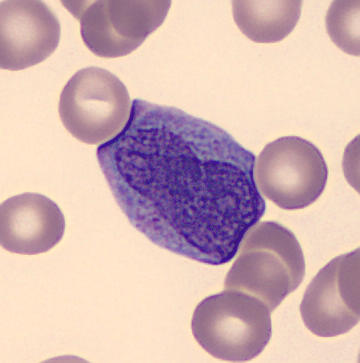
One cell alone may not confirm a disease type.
Stained blood film.
Classified as an acute promyelocytic leukemia (AML-M3) cell.